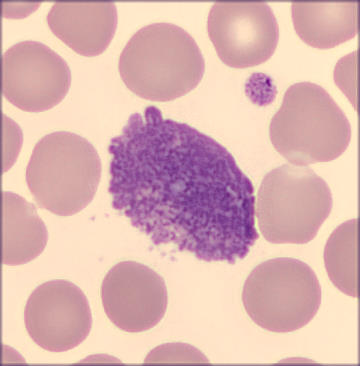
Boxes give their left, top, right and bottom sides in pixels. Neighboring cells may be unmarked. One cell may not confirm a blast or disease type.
Stained blood film.
left=105, top=109, right=256, bottom=264: lysed cell